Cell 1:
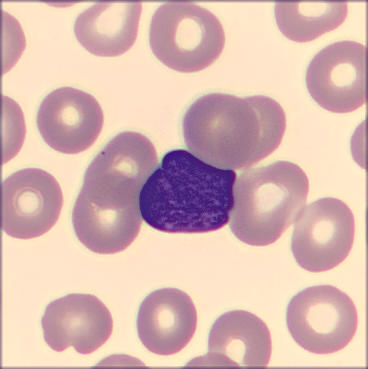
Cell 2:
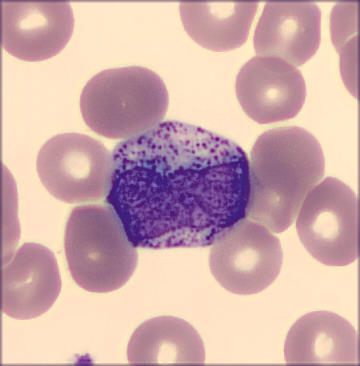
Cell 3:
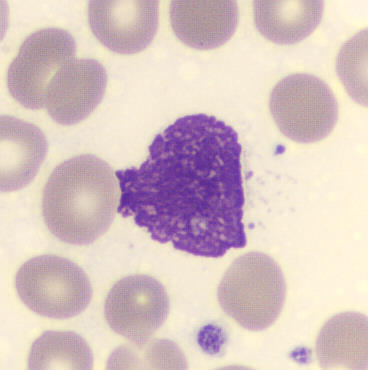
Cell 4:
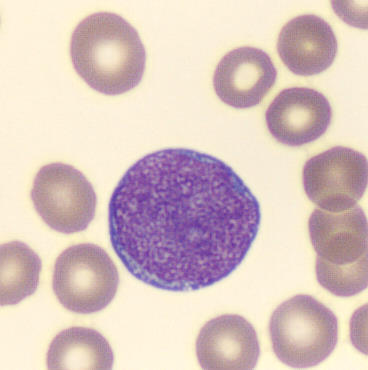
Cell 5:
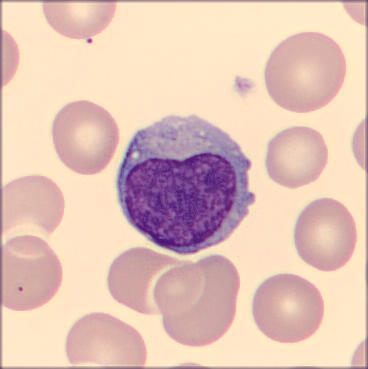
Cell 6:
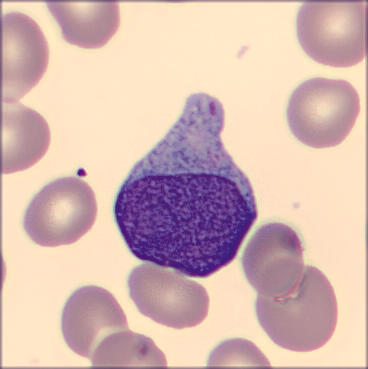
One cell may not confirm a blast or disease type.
Stained blood films; one typed cell per picture, not always from one patient.
Cell 1: follicular lymphoma cell
Cell 2: metamyelocyte
Cell 3: lysed cell
Cell 4: undifferentiated blast
Cell 5: lymphocyte
Cell 6: myeloblast